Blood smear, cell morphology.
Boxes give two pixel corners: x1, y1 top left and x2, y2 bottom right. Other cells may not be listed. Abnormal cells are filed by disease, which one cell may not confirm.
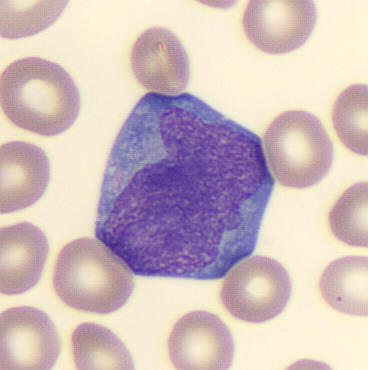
x1=89 y1=84 x2=274 y2=284: undifferentiated blast